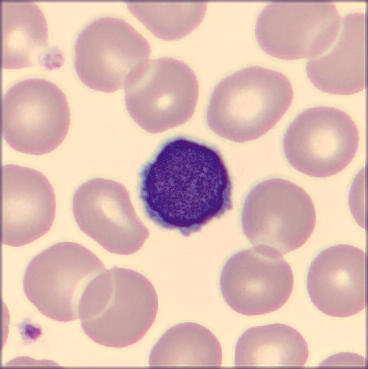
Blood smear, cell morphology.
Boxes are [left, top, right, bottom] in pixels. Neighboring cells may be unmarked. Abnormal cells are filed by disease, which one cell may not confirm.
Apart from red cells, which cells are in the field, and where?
Chronic lymphocytic leukemia cell: [136, 133, 232, 234]